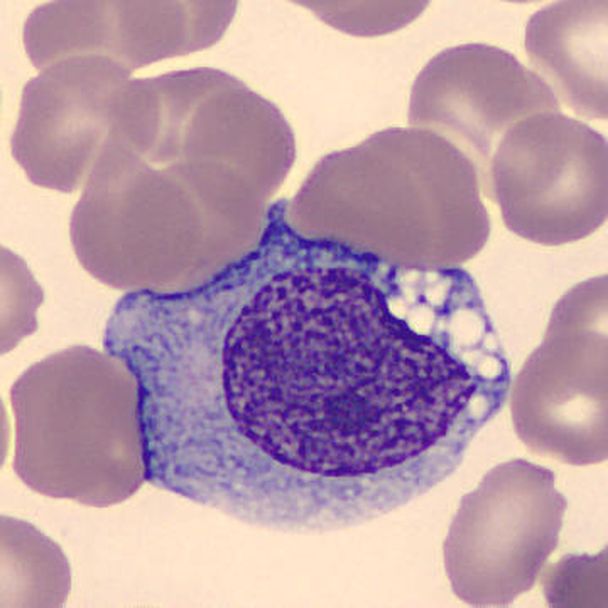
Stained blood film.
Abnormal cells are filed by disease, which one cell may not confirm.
Monoblast.